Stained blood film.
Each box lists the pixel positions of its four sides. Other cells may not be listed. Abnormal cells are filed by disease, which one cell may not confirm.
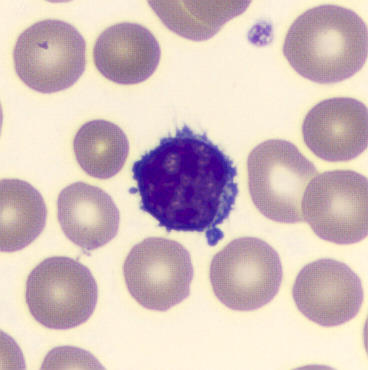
Lymphocyte: left=130, top=124, right=240, bottom=235